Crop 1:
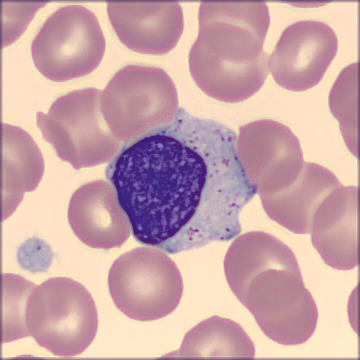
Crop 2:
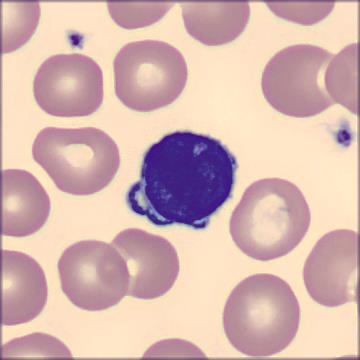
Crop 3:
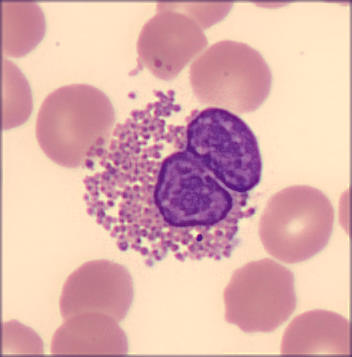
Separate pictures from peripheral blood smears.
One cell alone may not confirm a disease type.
Crop 1: large granular lymphocyte
Crop 2: Sézary cell
Crop 3: eosinophil